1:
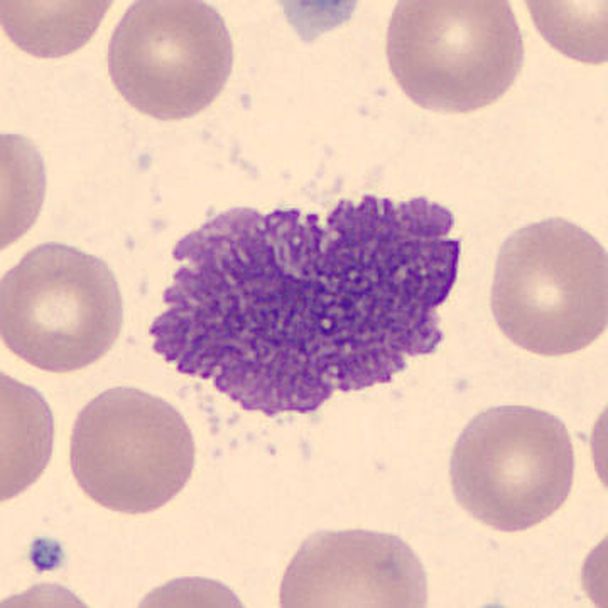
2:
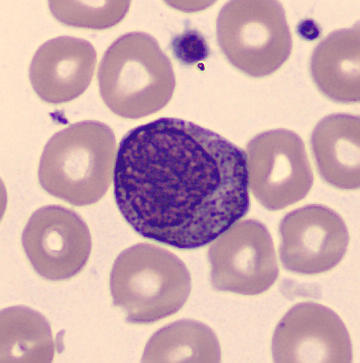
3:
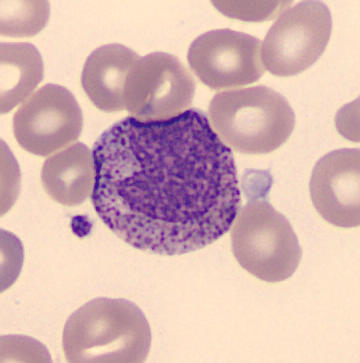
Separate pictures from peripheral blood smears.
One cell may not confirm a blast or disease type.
1: lysed cell
2: myelocyte
3: myelocyte